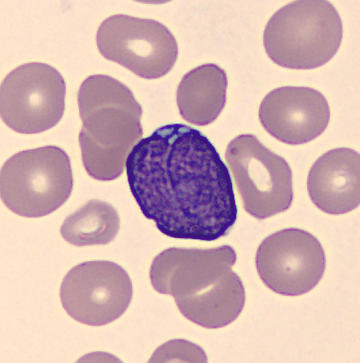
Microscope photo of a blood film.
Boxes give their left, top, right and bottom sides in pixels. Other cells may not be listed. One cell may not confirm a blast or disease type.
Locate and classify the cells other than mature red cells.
Lymphoblast: left=124, top=121, right=237, bottom=243